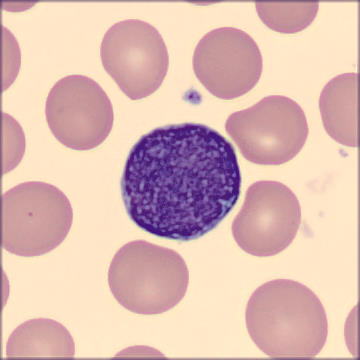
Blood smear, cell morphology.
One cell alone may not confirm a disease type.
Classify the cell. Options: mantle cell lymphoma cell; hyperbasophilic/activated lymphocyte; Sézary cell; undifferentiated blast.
Undifferentiated blast.